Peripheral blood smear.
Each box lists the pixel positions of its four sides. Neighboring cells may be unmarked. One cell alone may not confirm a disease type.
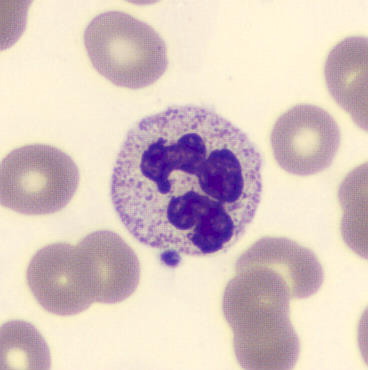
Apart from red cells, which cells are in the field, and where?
Neutrophil: left=108, top=101, right=265, bottom=258